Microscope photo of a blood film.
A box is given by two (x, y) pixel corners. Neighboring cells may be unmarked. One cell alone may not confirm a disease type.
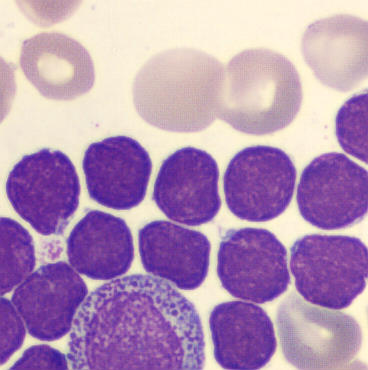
Follicular lymphoma cell: (3, 146)-(81, 233)
Follicular lymphoma cell: (11, 260)-(72, 330)
Promyelocyte: (47, 275)-(197, 370)
Follicular lymphoma cell: (80, 134)-(152, 210)
Follicular lymphoma cell: (133, 220)-(213, 290)
Follicular lymphoma cell: (200, 142)-(290, 215)
Follicular lymphoma cell: (209, 306)-(286, 370)
Follicular lymphoma cell: (217, 224)-(292, 294)
Follicular lymphoma cell: (287, 229)-(367, 308)
Follicular lymphoma cell: (306, 147)-(368, 222)
10 cells are marked: follicular lymphoma cell (9) and promyelocyte (1).